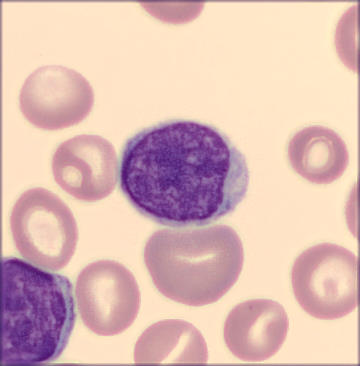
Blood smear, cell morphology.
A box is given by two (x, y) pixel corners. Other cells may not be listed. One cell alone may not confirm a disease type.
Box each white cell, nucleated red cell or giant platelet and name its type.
Chronic lymphocytic leukemia cell: (0, 253)-(92, 366)
Chronic lymphocytic leukemia cell: (118, 116)-(248, 229)